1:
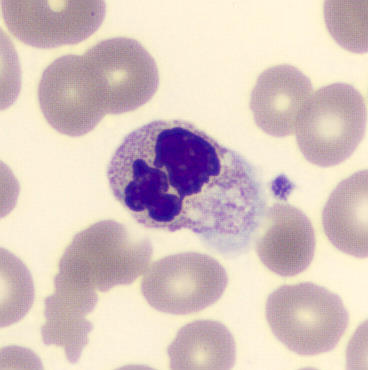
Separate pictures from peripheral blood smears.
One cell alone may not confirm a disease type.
Neutrophil.
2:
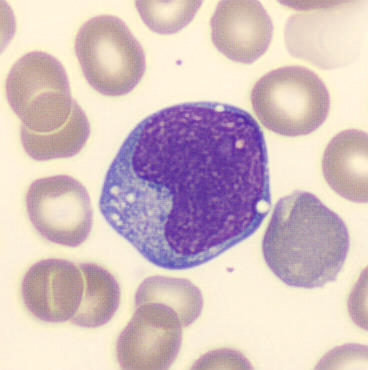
Hyperbasophilic/activated lymphocyte.
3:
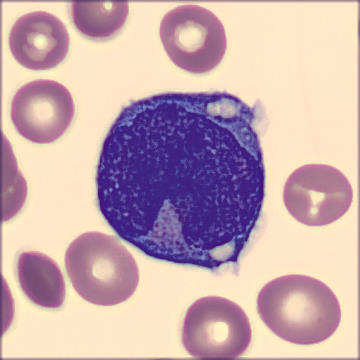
Acute promyelocytic leukemia (AML-M3) cell.